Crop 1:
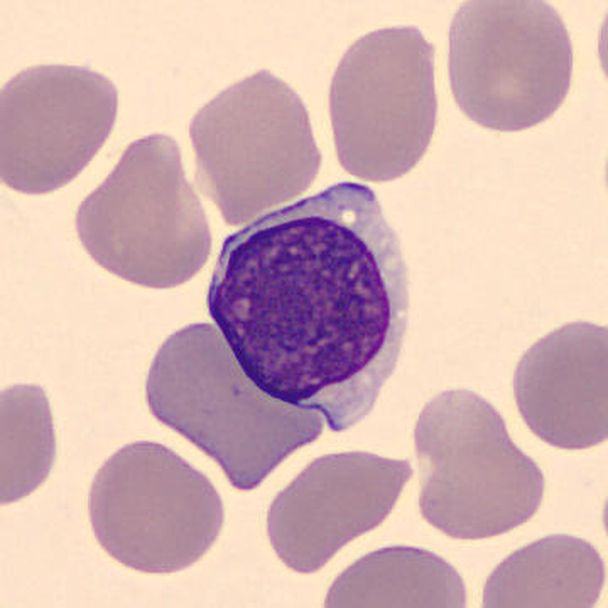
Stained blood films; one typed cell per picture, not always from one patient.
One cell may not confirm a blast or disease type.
Marginal zone lymphoma cell.
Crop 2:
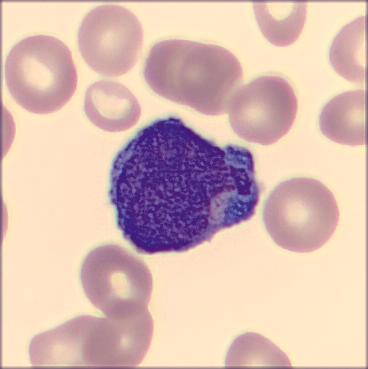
Acute promyelocytic leukemia (AML-M3) cell.